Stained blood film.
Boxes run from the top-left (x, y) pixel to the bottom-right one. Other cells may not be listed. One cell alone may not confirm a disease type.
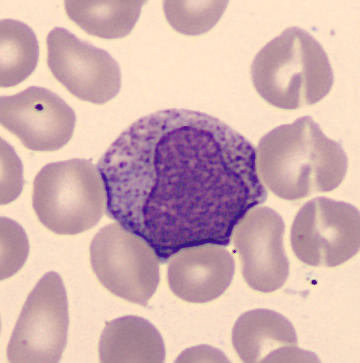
Myelocyte: (97, 105) to (263, 261)